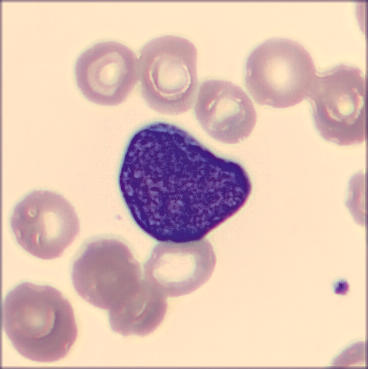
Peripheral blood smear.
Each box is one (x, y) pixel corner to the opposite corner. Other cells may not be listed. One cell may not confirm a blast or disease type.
(115, 117) to (251, 246): lymphoblast